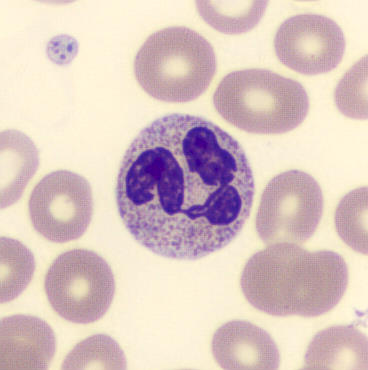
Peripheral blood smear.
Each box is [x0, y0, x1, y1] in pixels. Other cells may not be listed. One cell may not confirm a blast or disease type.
Neutrophil: [113, 111, 258, 263]